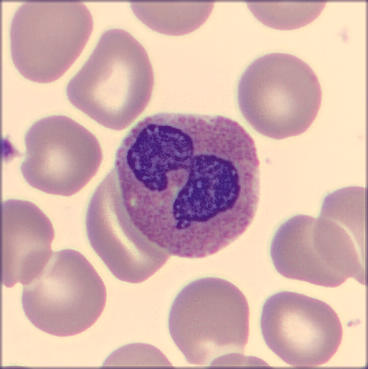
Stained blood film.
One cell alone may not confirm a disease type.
The cell is an eosinophil.